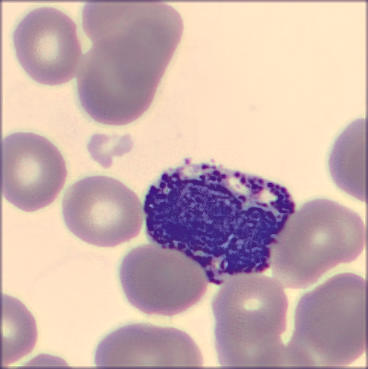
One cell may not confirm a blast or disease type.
Stained blood film.
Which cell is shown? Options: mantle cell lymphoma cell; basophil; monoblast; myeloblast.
The cell is a basophil.